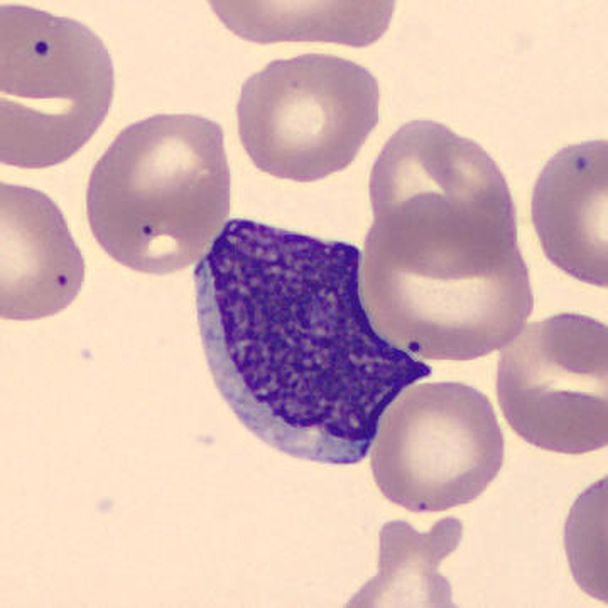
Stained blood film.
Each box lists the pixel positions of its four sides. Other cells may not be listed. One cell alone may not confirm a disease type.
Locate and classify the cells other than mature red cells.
Myeloblast: left=187, top=216, right=424, bottom=467